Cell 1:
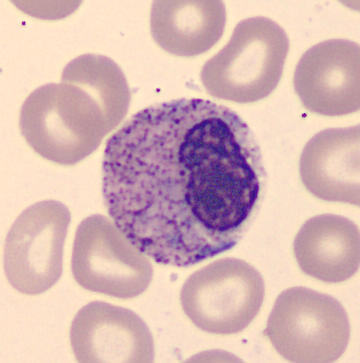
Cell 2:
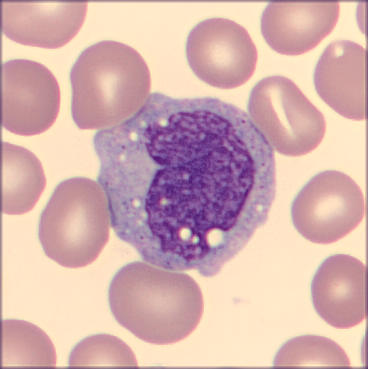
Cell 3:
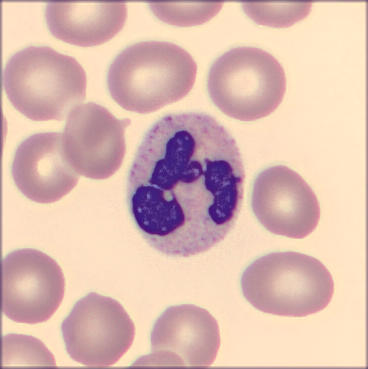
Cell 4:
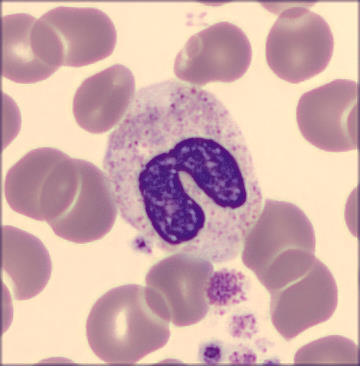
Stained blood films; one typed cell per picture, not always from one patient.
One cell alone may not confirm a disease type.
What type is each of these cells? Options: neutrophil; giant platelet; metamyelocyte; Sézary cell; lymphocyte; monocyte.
Cell 1: metamyelocyte
Cell 2: monocyte
Cell 3: neutrophil
Cell 4: neutrophil